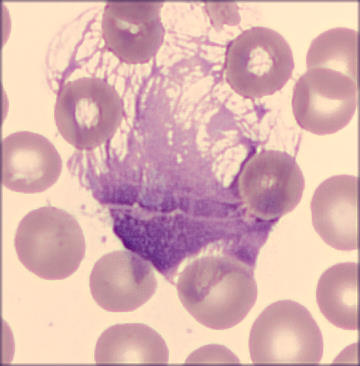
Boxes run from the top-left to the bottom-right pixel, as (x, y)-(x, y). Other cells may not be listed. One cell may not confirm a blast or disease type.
Microscope photo of a blood film.
Lysed cell: (72, 70)-(283, 271)